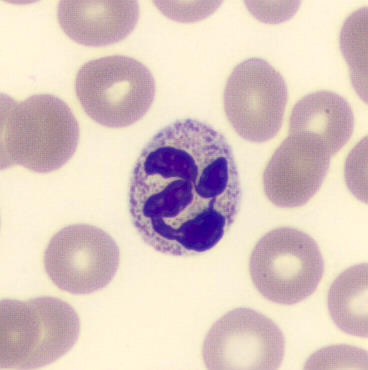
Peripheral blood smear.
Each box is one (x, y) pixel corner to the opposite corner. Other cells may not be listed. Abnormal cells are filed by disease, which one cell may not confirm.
(127, 117) to (243, 258): neutrophil